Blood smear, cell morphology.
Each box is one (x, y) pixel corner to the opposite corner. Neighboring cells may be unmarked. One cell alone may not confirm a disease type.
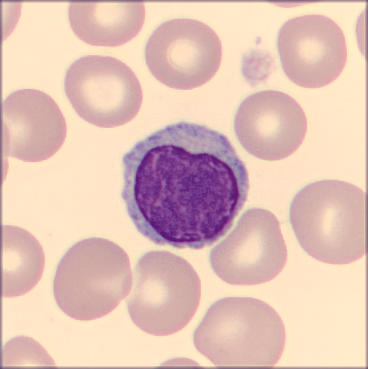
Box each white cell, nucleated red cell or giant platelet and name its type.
Lymphocyte: (120, 121) to (249, 249)